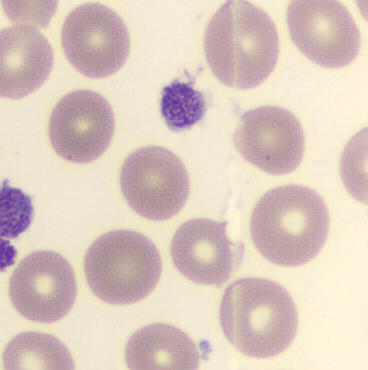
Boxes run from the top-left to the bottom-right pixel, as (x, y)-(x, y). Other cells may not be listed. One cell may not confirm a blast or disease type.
Stained blood film.
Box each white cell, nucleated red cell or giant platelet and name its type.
Giant platelet: (151, 60)-(199, 132)